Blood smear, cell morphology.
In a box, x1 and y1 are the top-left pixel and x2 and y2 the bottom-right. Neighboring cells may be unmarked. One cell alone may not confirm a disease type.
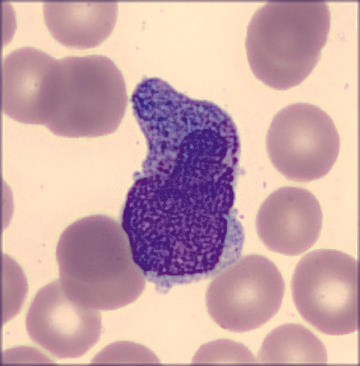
Acute promyelocytic leukemia (AML-M3) cell: x1=119 y1=77 x2=245 y2=292